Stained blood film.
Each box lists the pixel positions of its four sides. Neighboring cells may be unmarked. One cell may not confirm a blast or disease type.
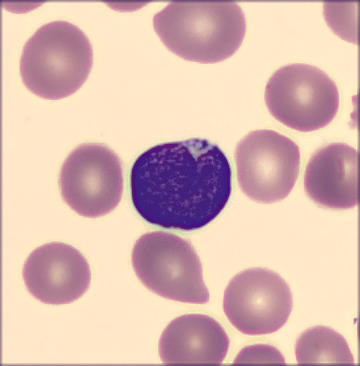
left=128, top=134, right=233, bottom=231: follicular lymphoma cell